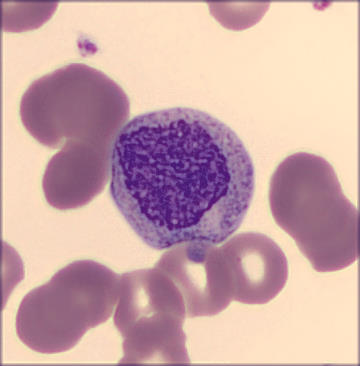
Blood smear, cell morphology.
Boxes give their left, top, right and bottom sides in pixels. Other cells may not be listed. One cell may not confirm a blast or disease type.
Myelocyte: left=108, top=103, right=255, bottom=251